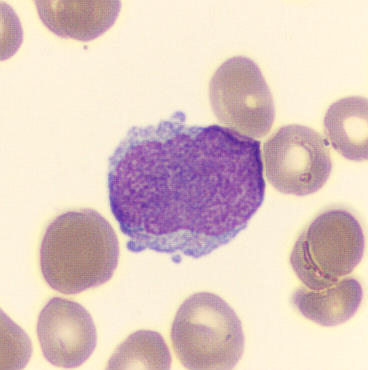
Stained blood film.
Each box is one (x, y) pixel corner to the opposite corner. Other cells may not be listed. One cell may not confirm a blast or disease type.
Acute promyelocytic leukemia (AML-M3) cell: (104, 111) to (270, 262)